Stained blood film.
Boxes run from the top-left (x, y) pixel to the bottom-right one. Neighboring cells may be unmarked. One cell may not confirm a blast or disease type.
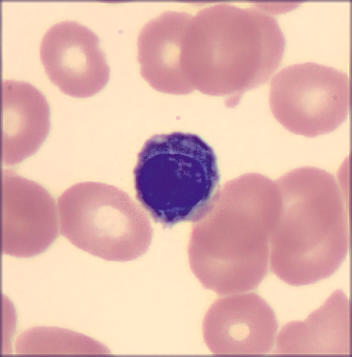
(132, 129) to (221, 225): erythroblast